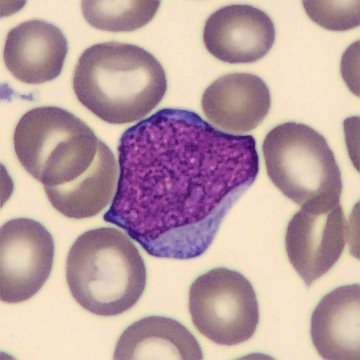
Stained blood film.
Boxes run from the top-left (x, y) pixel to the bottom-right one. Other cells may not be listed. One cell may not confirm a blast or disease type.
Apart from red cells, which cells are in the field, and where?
Undifferentiated blast: (102, 105) to (261, 261)